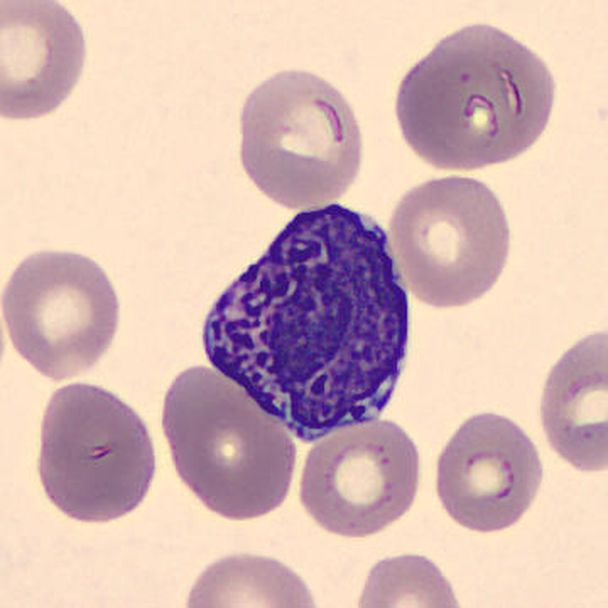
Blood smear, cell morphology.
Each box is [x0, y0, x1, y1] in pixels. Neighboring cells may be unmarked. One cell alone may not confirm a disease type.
Basophil: [174, 165, 434, 437]